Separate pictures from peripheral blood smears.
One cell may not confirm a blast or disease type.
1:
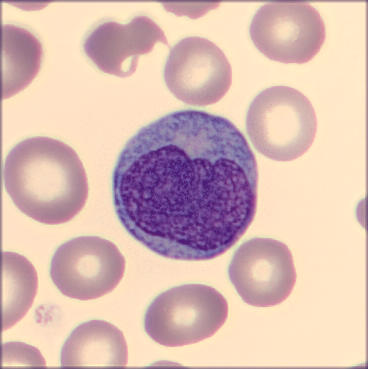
Monocyte.
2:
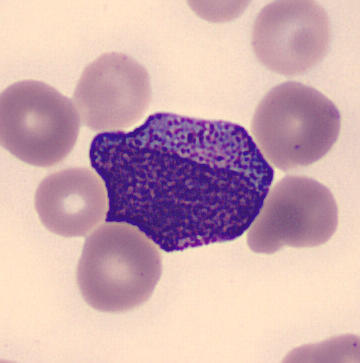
Promyelocyte.